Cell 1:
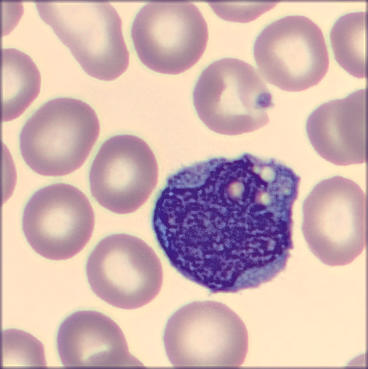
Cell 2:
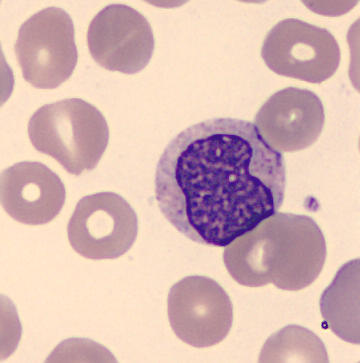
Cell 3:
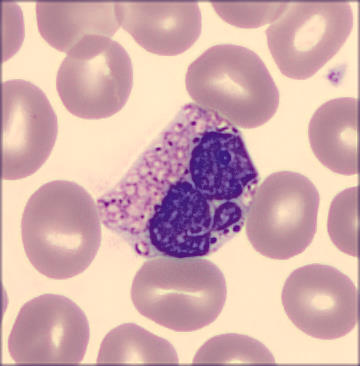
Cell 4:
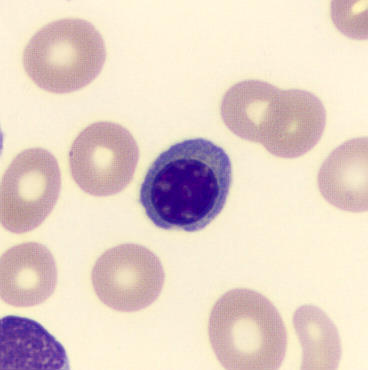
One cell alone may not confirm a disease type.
Separate pictures from peripheral blood smears.
Cell 1: monocyte
Cell 2: metamyelocyte
Cell 3: basophil
Cell 4: erythroblast